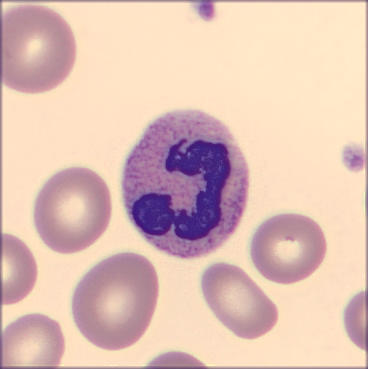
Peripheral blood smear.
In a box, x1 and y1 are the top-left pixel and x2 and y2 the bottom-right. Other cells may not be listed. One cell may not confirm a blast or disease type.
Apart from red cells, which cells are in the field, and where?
Neutrophil: x1=119 y1=107 x2=251 y2=259